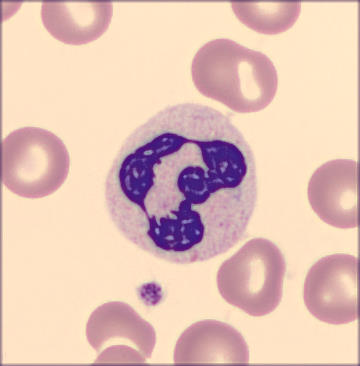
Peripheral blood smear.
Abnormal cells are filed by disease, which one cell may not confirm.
Cell type: neutrophil.